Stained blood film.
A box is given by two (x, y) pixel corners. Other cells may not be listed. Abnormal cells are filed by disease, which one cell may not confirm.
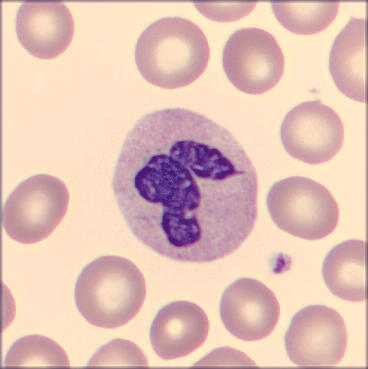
(111, 107)-(259, 264): neutrophil